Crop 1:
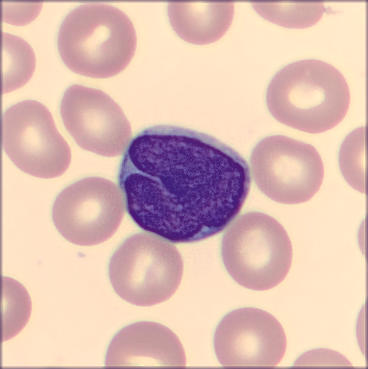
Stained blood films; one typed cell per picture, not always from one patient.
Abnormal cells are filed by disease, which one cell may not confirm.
Lymphoblast.
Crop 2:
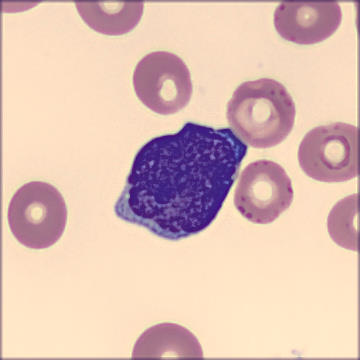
Lymphoblast.